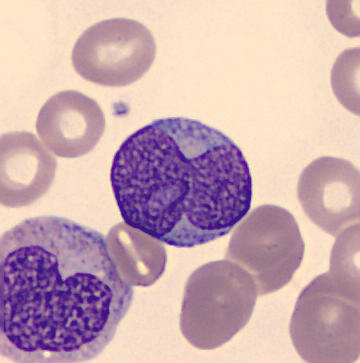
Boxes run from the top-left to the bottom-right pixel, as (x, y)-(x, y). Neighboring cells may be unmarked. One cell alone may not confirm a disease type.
Stained blood film.
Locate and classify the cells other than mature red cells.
Metamyelocyte: (0, 233)-(122, 337)
Myeloblast: (107, 114)-(254, 250)